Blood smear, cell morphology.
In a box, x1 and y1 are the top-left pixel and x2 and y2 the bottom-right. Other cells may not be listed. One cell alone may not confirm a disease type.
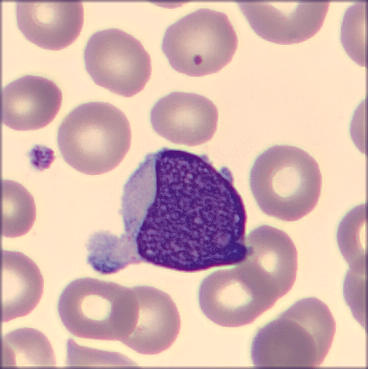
x1=70 y1=145 x2=199 y2=275: myeloblast